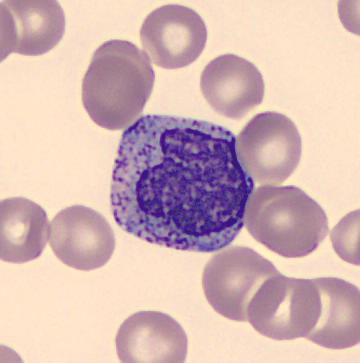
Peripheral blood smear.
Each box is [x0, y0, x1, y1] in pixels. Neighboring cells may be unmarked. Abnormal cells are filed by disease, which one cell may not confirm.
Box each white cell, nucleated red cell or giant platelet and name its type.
Myelocyte: [106, 112, 253, 256]